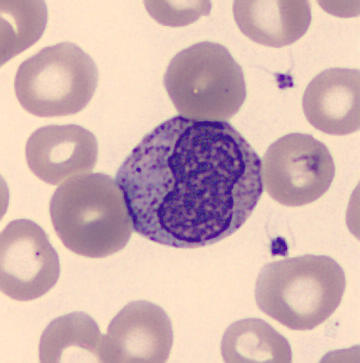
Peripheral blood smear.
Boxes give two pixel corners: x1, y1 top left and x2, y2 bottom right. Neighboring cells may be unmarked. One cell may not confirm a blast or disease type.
Metamyelocyte: x1=113 y1=113 x2=264 y2=250